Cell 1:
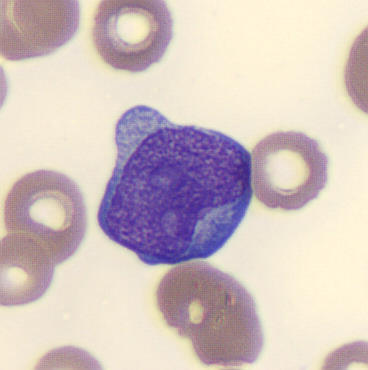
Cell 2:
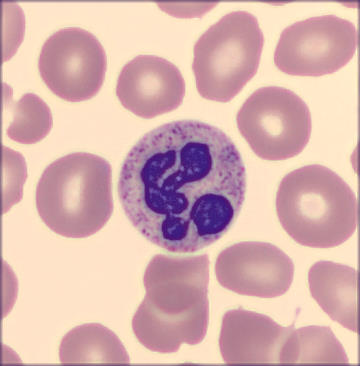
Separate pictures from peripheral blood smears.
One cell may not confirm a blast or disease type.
Cell 1: myeloblast
Cell 2: neutrophil